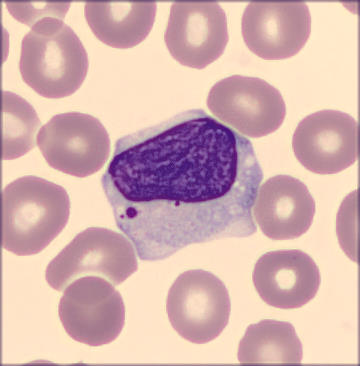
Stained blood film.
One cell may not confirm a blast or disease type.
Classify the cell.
Large granular lymphocyte.